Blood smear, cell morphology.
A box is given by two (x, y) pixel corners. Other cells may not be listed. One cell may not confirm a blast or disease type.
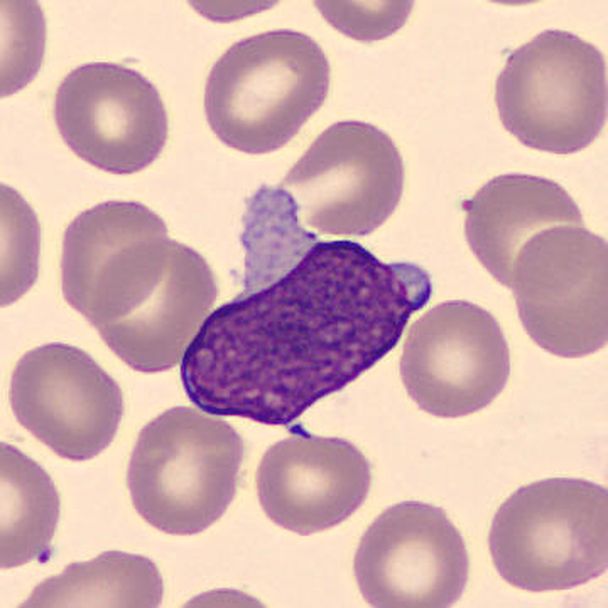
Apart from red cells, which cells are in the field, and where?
Myeloblast: (179, 190)-(412, 430)